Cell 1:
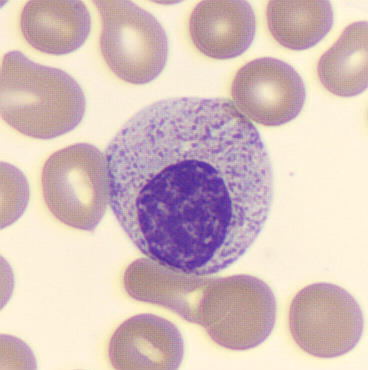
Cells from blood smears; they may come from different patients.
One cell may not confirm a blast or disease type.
Myelocyte.
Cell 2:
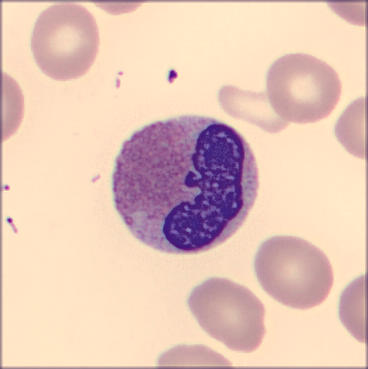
Eosinophil.
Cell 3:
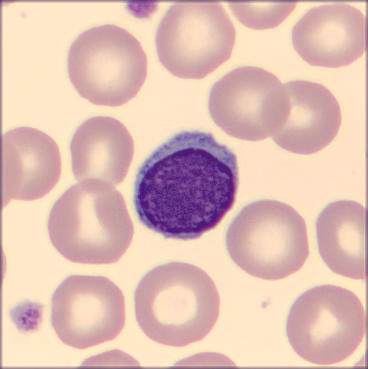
Lymphocyte.
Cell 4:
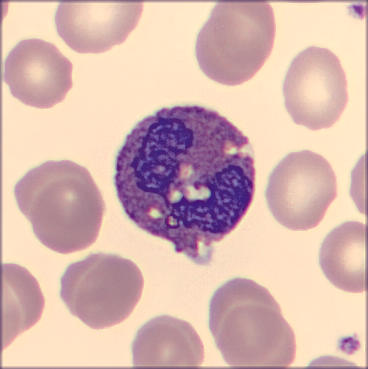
Eosinophil.
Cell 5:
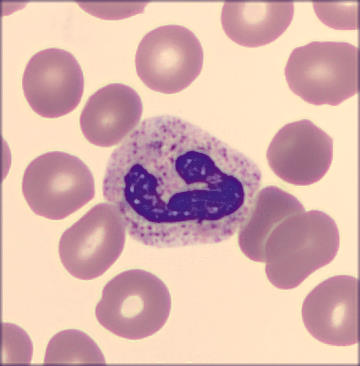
Neutrophil.
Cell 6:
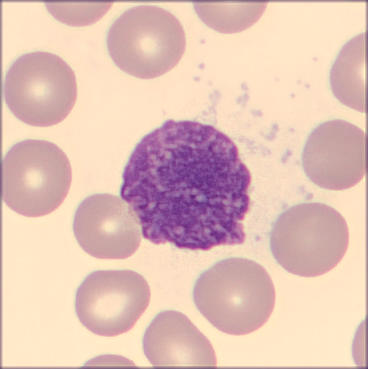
Lysed cell.